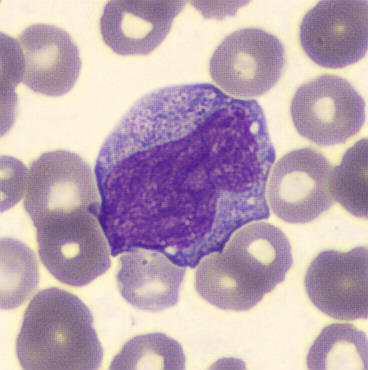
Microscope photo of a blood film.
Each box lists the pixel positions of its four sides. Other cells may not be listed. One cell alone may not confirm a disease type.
left=87, top=80, right=279, bottom=269: monoblast